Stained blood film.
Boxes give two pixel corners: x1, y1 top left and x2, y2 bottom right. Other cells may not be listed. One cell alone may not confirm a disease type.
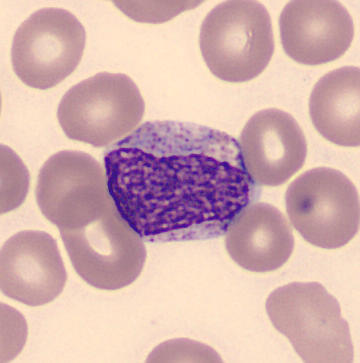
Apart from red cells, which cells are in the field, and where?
Myelocyte: x1=101 y1=116 x2=256 y2=245